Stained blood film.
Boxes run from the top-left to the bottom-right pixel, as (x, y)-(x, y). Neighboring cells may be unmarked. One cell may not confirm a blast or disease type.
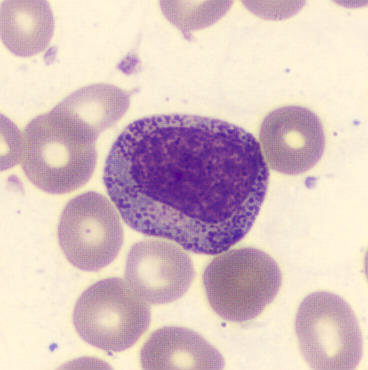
Myelocyte or promyelocyte (labeled differently on repeated readings): (102, 106)-(271, 257)